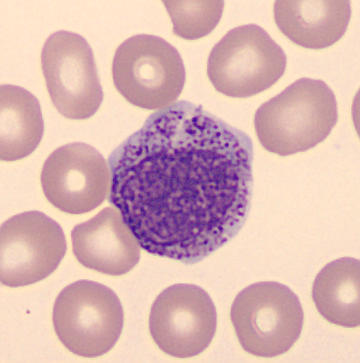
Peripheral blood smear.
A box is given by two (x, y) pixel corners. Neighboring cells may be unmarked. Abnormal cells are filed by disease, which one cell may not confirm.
Myelocyte: (107, 100)-(255, 264)